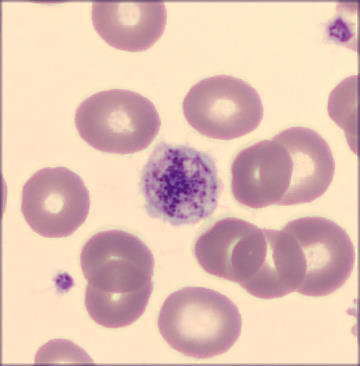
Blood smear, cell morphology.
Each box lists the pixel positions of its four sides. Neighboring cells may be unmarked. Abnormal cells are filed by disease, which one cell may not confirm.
Giant platelet: left=138, top=143, right=222, bottom=225